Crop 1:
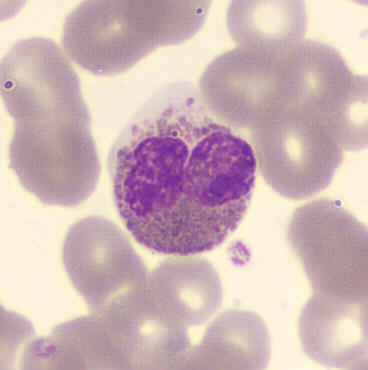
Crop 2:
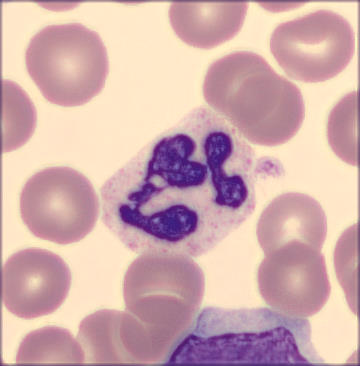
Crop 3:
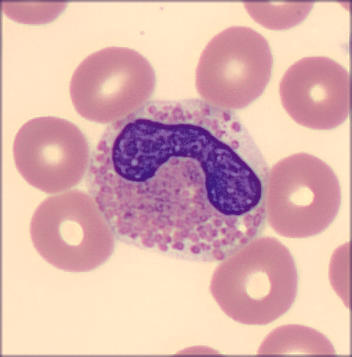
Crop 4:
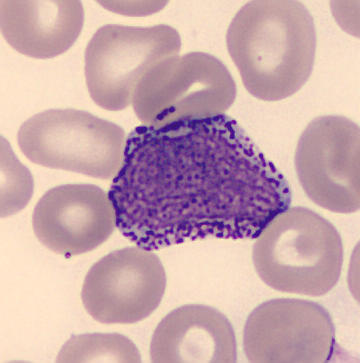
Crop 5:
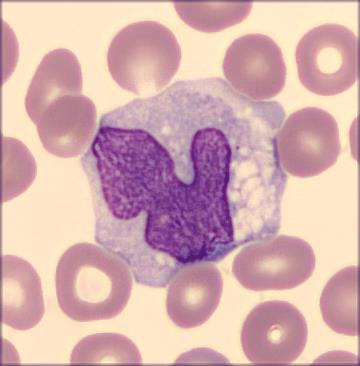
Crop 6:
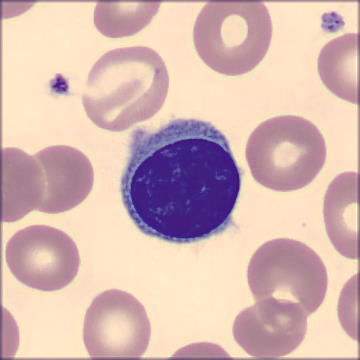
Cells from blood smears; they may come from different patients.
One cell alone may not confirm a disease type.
Crop 1: eosinophil
Crop 2: neutrophil
Crop 3: eosinophil
Crop 4: promyelocyte
Crop 5: monocyte
Crop 6: Sézary cell